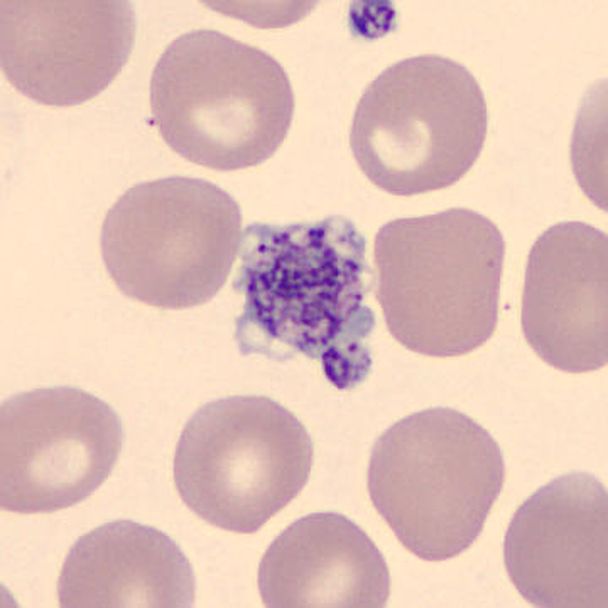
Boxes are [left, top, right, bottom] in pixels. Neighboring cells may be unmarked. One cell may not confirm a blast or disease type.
Blood smear, cell morphology.
[233, 212, 374, 371]: giant platelet